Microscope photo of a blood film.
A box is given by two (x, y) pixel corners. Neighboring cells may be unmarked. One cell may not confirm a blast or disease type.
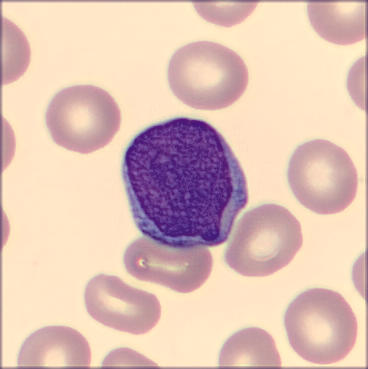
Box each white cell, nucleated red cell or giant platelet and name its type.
Undifferentiated blast: (121, 114)-(248, 251)